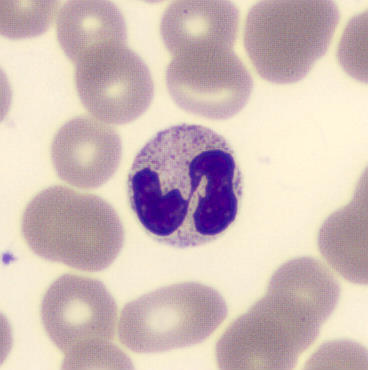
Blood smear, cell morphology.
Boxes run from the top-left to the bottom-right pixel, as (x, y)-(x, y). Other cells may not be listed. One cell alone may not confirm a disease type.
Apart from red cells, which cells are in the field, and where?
Neutrophil: (126, 121)-(244, 250)